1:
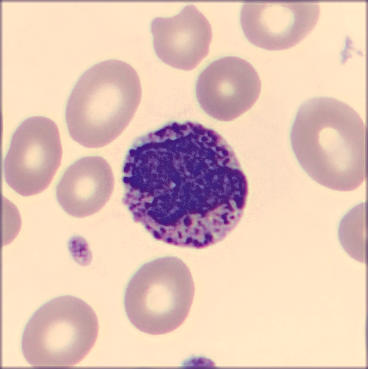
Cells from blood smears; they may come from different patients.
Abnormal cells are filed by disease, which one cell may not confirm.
Basophil.
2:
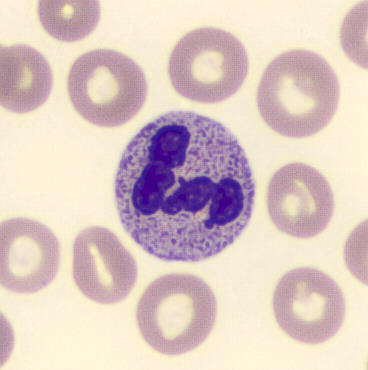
Neutrophil.